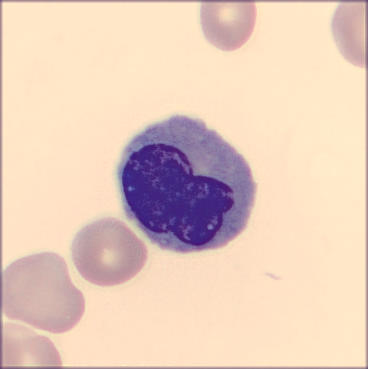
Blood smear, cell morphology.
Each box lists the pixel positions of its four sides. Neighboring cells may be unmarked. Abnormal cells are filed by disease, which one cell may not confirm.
left=115, top=113, right=257, bottom=257: erythroblast